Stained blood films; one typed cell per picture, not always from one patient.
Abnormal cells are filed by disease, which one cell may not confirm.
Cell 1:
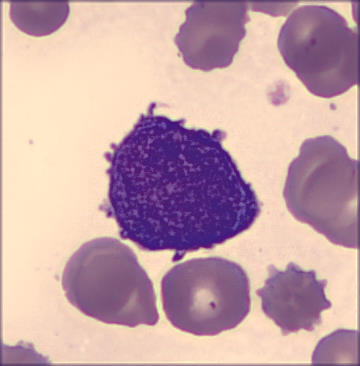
Acute promyelocytic leukemia (AML-M3) cell.
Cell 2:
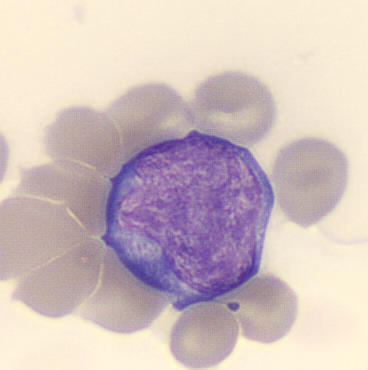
Hyperbasophilic/activated lymphocyte.